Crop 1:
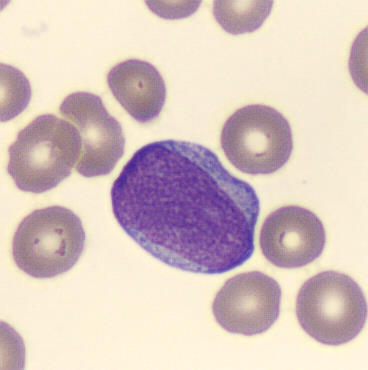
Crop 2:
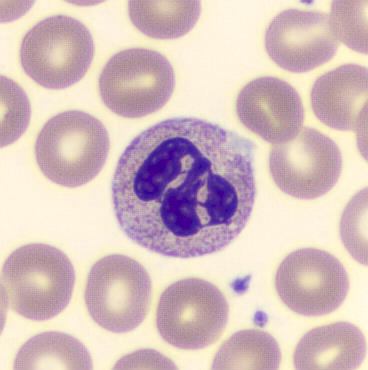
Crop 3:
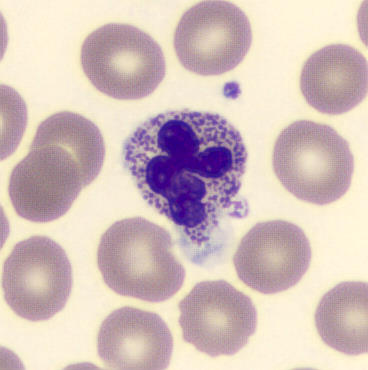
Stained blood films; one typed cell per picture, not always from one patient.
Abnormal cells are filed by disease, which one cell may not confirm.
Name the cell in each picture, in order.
Crop 1: undifferentiated blast
Crop 2: neutrophil
Crop 3: neutrophil